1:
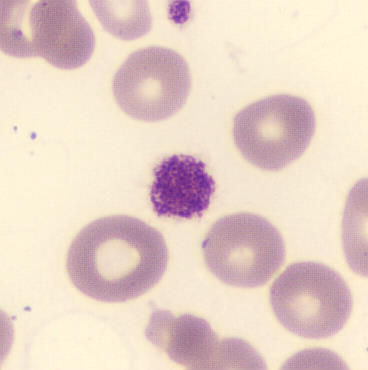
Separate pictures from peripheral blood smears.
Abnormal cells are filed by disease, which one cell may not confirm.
Giant platelet.
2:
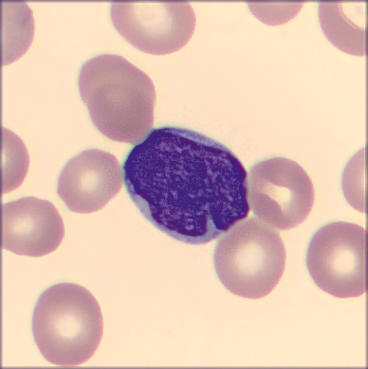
Lymphoblast.